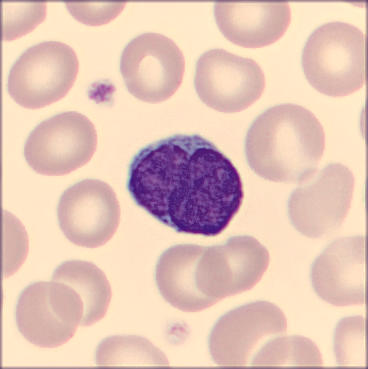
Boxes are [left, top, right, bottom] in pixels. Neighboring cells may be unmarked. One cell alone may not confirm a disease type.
Blood smear, cell morphology.
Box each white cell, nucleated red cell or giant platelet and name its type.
Sézary cell: [125, 131, 244, 238]